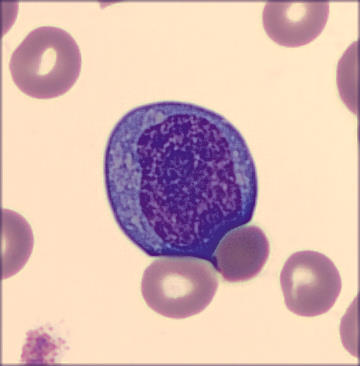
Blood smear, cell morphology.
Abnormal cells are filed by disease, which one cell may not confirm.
Hyperbasophilic/activated lymphocyte.